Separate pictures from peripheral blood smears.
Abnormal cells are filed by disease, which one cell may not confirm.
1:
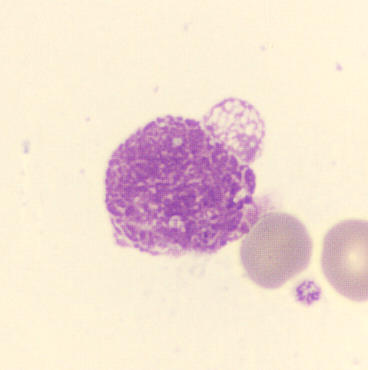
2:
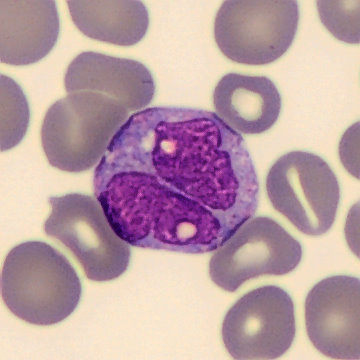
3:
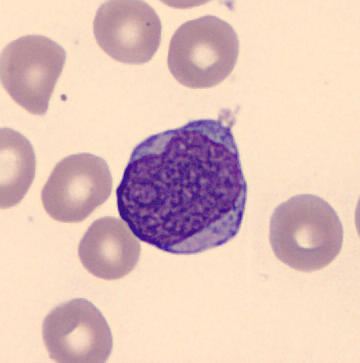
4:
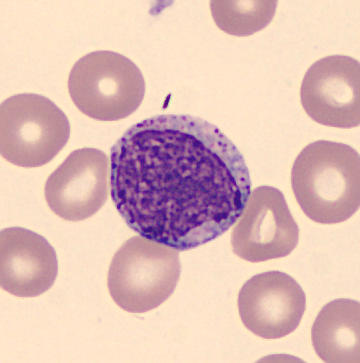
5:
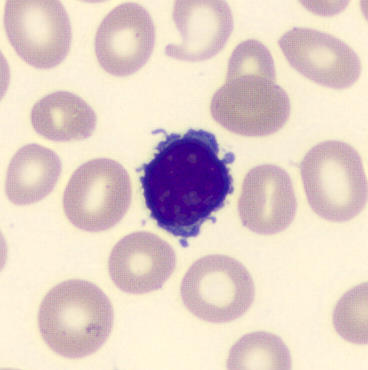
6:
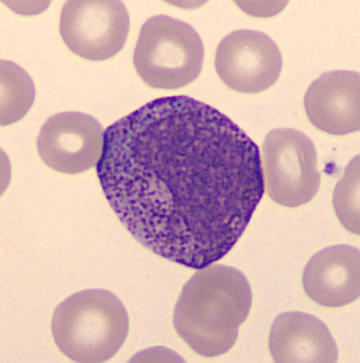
1: lysed cell
2: monocyte
3: myeloblast
4: myelocyte
5: lymphocyte
6: promyelocyte